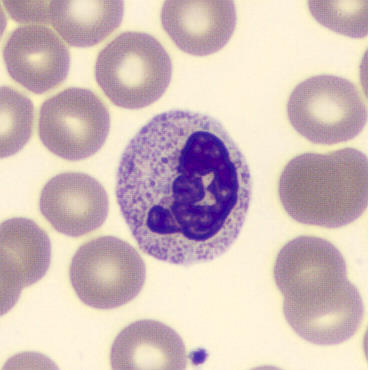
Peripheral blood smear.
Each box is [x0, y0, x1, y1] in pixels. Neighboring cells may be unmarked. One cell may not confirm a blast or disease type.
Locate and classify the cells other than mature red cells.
Neutrophil: [112, 108, 255, 268]